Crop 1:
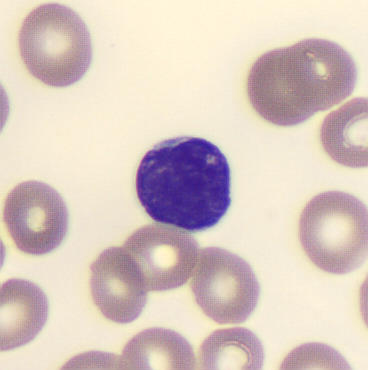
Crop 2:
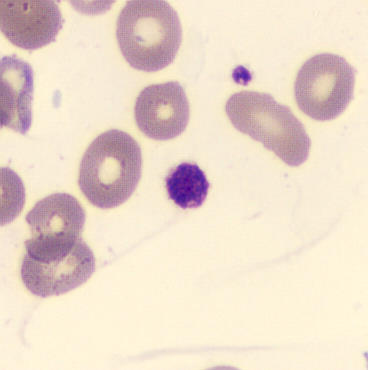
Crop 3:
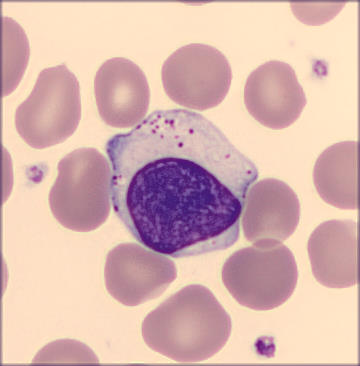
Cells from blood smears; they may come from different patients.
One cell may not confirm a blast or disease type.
Crop 1: lymphoblast
Crop 2: giant platelet
Crop 3: large granular lymphocyte